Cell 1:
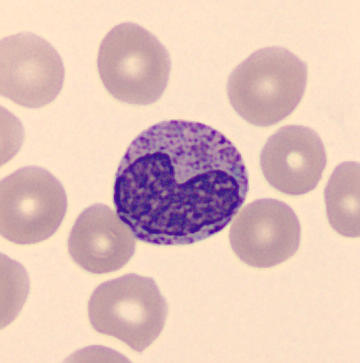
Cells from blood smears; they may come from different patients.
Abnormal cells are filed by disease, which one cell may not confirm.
Metamyelocyte.
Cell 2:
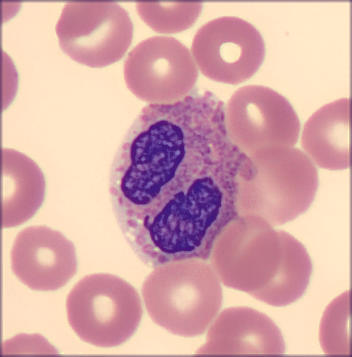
Eosinophil.